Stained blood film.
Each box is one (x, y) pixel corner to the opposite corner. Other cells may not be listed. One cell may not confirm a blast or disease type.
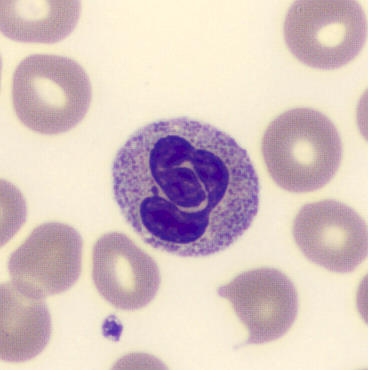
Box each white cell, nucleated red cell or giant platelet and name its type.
Neutrophil: (109, 114) to (262, 261)